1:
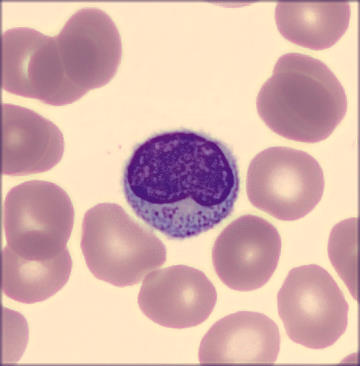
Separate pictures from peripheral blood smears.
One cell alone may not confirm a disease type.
Large granular lymphocyte.
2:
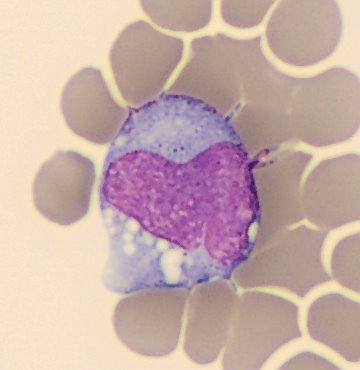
Monocyte.
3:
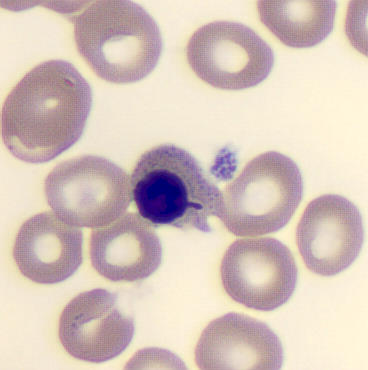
Erythroblast.
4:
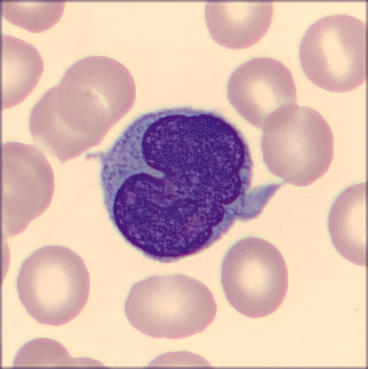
Sézary cell.
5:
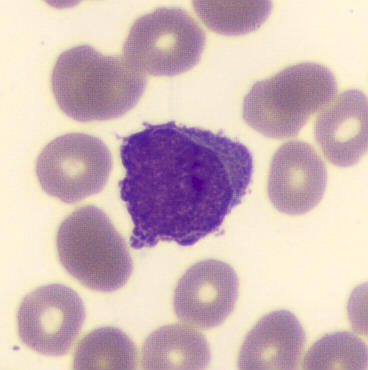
Acute promyelocytic leukemia (AML-M3) cell.
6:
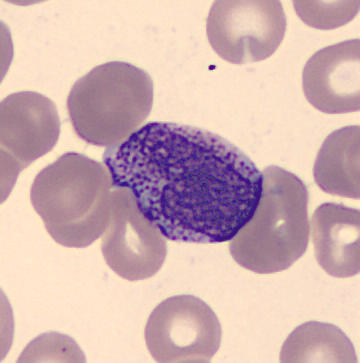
Myelocyte.